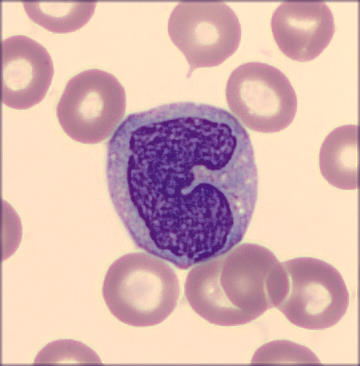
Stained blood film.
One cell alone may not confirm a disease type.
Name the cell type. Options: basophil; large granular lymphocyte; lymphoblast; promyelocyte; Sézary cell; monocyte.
The cell is a monocyte.